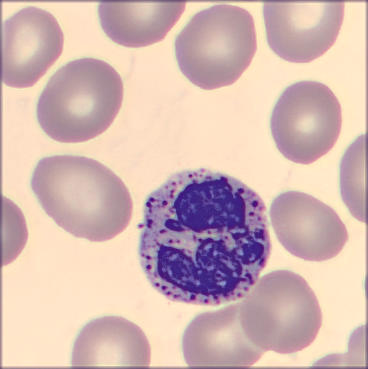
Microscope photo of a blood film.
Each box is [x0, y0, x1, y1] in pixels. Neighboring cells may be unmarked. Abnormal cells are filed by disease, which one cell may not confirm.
Basophil: [135, 164, 270, 307]